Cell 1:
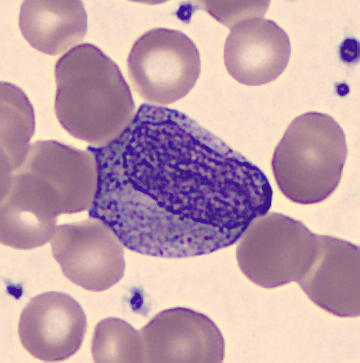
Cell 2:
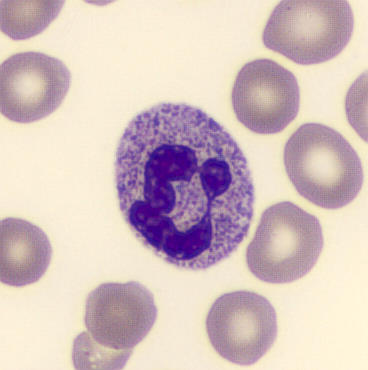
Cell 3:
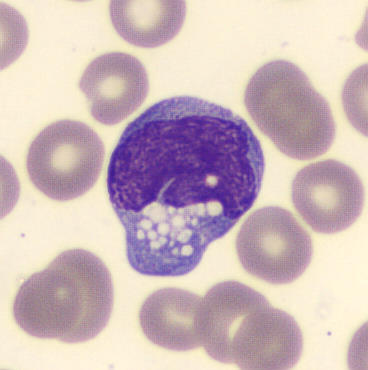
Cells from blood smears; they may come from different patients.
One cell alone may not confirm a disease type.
Cell 1: myelocyte
Cell 2: neutrophil
Cell 3: monocyte